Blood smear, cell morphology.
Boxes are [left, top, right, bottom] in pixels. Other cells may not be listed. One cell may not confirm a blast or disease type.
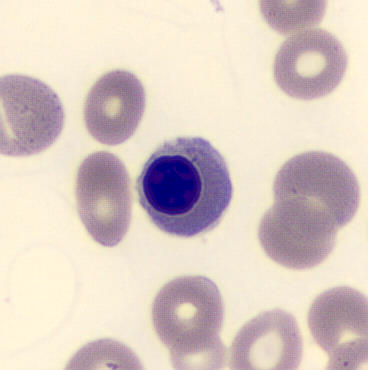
[136, 134, 234, 239]: erythroblast